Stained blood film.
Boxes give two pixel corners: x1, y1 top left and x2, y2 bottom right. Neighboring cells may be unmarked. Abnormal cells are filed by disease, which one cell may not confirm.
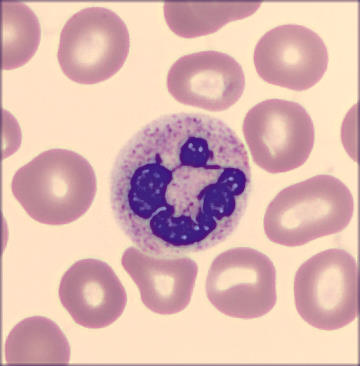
x1=108 y1=113 x2=252 y2=259: neutrophil